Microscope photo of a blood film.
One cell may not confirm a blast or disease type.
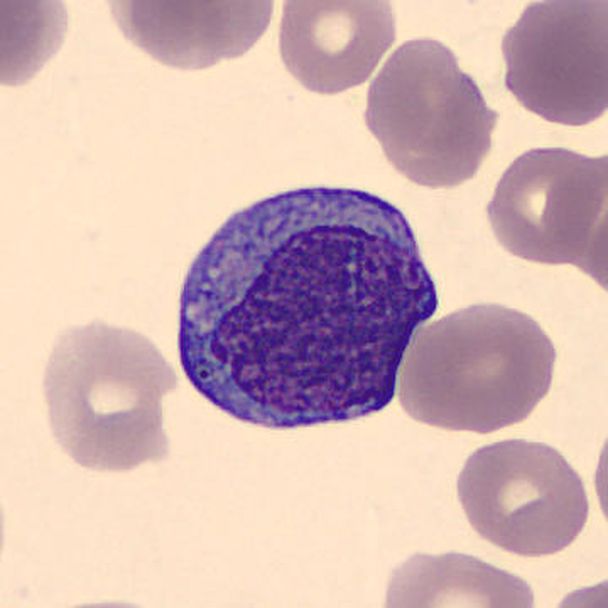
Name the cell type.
The cell is a myeloblast.